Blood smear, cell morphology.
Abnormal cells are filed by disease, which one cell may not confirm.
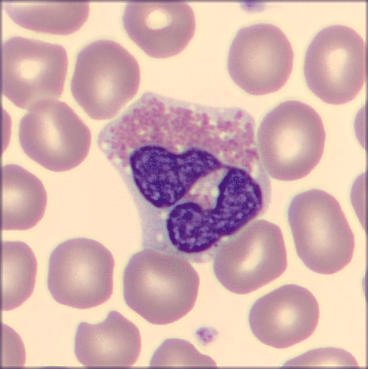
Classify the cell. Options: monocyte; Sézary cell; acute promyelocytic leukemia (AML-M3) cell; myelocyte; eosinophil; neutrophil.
Eosinophil.